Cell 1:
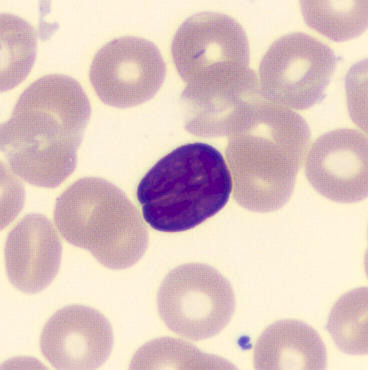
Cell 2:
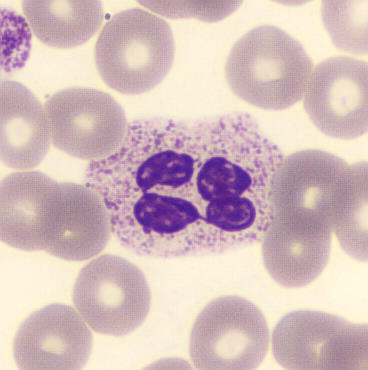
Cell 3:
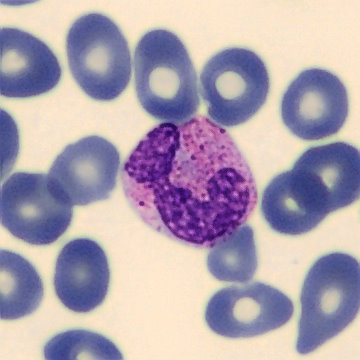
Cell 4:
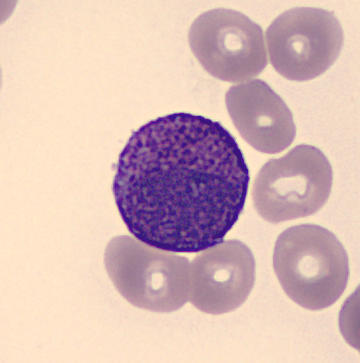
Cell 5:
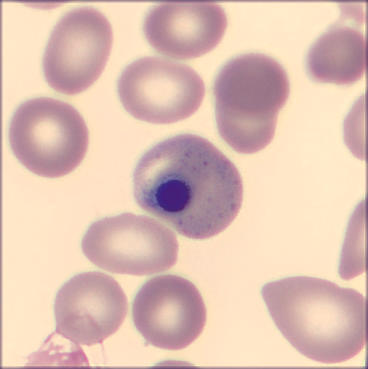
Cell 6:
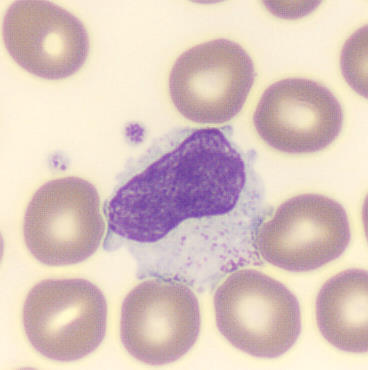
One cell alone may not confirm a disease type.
Cells from blood smears; they may come from different patients.
Cell 1: follicular lymphoma cell
Cell 2: neutrophil
Cell 3: neutrophil
Cell 4: acute promyelocytic leukemia (AML-M3) cell
Cell 5: erythroblast
Cell 6: large granular lymphocyte